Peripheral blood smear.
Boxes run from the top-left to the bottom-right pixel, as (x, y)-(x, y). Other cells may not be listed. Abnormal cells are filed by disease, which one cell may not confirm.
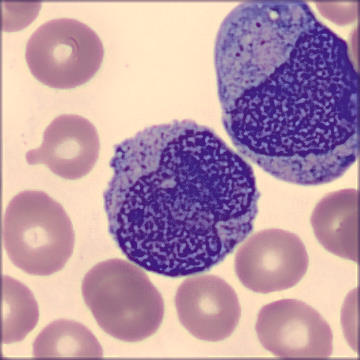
Acute promyelocytic leukemia (AML-M3) cell: (101, 116)-(259, 279)
Acute promyelocytic leukemia (AML-M3) cell: (209, 3)-(360, 187)